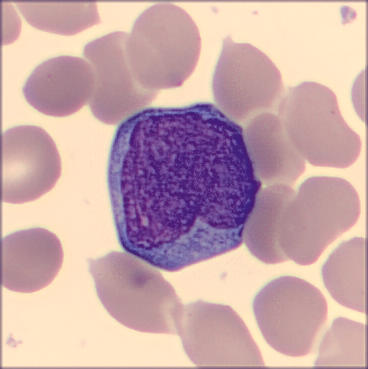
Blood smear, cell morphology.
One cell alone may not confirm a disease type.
This is a myeloblast.